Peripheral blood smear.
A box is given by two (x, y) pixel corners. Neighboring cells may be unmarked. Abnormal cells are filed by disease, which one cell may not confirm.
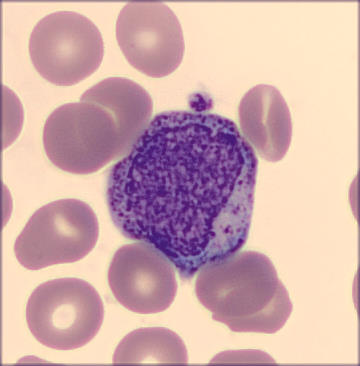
(104, 107)-(258, 278): myelocyte